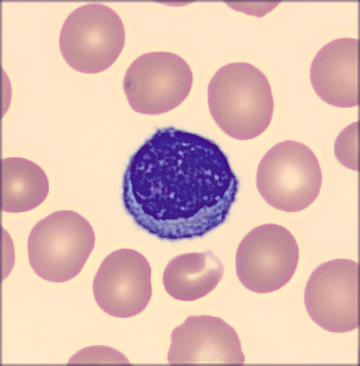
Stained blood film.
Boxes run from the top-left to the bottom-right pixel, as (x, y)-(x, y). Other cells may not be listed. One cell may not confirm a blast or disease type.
(120, 125)-(240, 242): lymphocyte